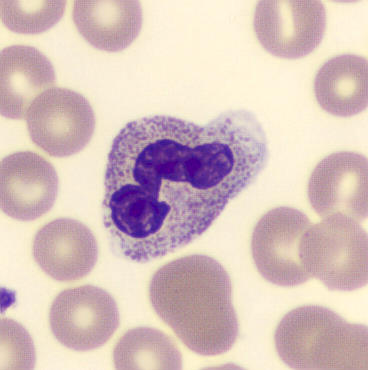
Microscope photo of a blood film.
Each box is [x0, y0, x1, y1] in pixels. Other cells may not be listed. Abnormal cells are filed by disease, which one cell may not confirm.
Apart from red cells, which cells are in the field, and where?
Neutrophil: [96, 111, 267, 265]